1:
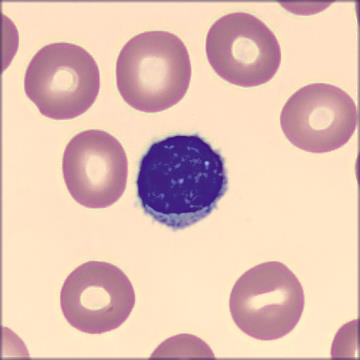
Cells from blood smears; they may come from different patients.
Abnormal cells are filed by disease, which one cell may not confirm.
Chronic lymphocytic leukemia cell.
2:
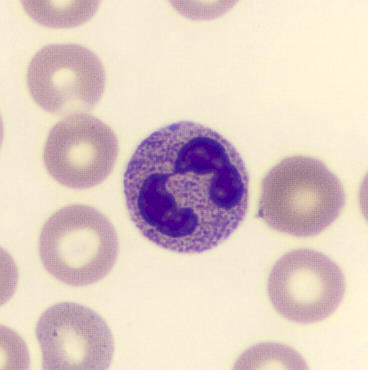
Neutrophil.
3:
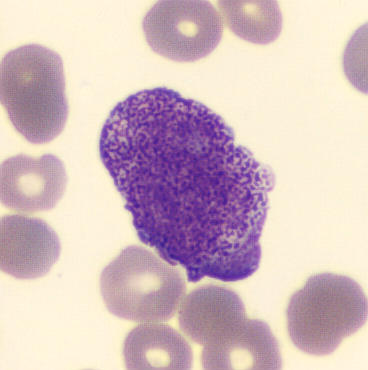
Acute promyelocytic leukemia (AML-M3) cell.
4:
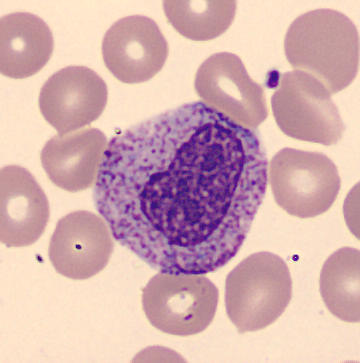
Myelocyte.
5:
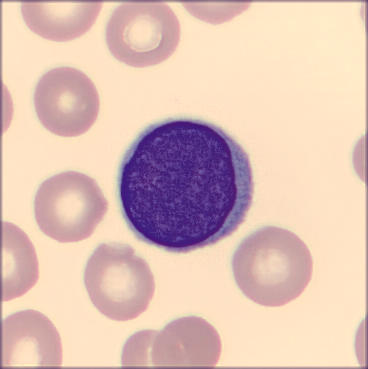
Sézary cell.
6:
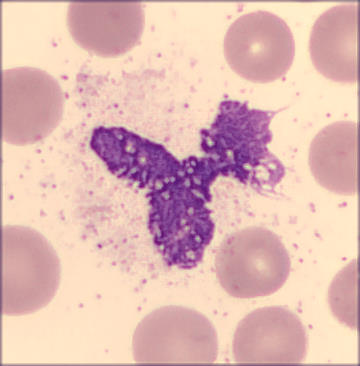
Lysed cell.
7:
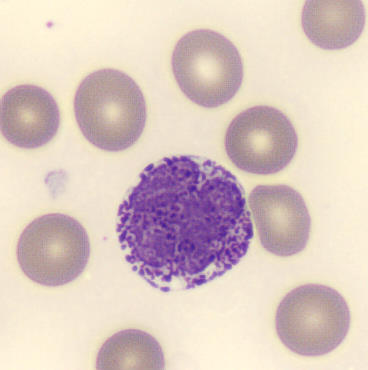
Basophil.
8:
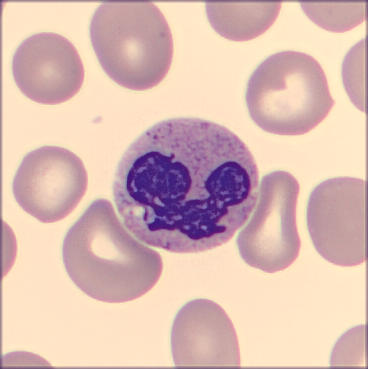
Neutrophil.